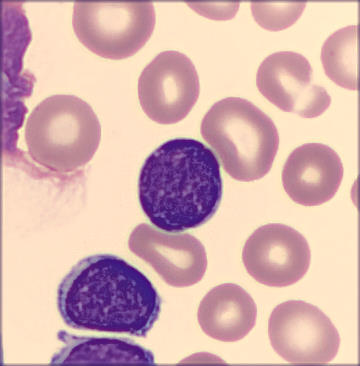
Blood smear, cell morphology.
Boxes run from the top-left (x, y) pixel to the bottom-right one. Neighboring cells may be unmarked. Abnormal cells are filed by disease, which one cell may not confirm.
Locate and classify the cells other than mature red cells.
Chronic lymphocytic leukemia cell: (54, 252) to (162, 340)
Chronic lymphocytic leukemia cell: (135, 134) to (221, 232)